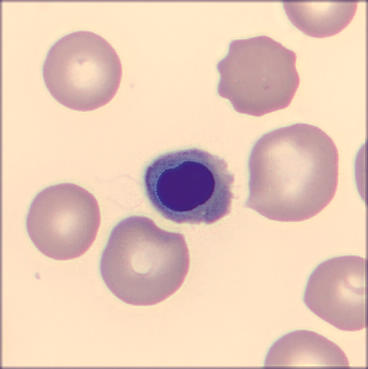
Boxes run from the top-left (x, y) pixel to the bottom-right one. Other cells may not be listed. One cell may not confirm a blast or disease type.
Microscope photo of a blood film.
(140, 145) to (235, 224): erythroblast